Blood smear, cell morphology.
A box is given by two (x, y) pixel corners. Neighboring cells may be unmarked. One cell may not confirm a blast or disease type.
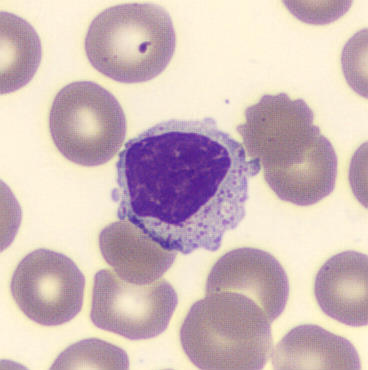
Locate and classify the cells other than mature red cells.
Large granular lymphocyte: (113, 116)-(250, 256)